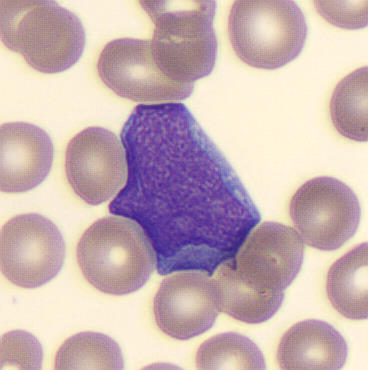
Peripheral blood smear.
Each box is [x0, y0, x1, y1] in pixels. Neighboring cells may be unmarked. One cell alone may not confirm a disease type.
Myeloblast: [105, 100, 262, 280]